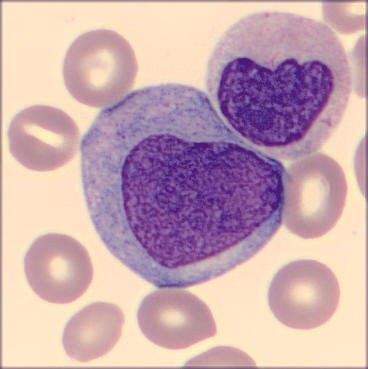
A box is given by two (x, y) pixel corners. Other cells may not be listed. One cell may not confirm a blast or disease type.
Stained blood film.
Monoblast: (67, 88)-(274, 298)
Neutrophil: (207, 7)-(352, 162)